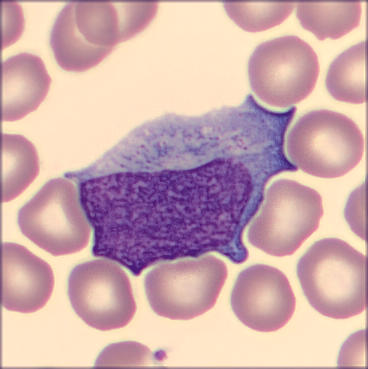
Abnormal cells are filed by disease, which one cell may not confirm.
Peripheral blood smear.
Classified as a hyperbasophilic/activated lymphocyte.